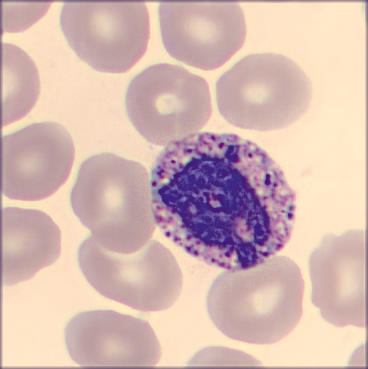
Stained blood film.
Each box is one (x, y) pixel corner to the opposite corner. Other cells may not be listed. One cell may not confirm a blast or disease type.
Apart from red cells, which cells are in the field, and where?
Basophil: (149, 129) to (296, 271)